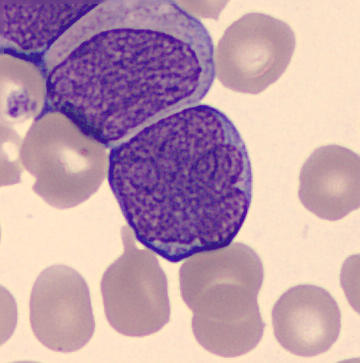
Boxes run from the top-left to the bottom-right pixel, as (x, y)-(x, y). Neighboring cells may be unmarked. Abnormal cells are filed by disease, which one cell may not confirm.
Blood smear, cell morphology.
Monoblast: (30, 2)-(216, 147)
Monoblast: (106, 105)-(255, 262)